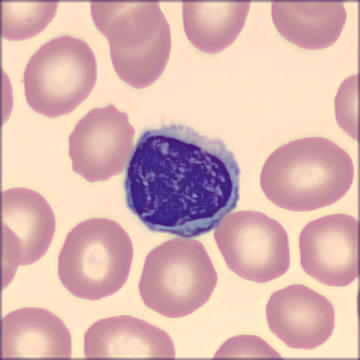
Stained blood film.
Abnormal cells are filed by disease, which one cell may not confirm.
Cell type: chronic lymphocytic leukemia cell.